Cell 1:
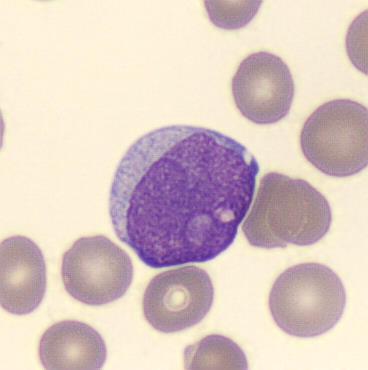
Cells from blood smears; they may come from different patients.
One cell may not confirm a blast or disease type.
Undifferentiated blast.
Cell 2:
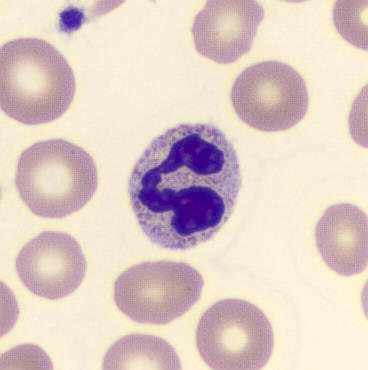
Neutrophil.
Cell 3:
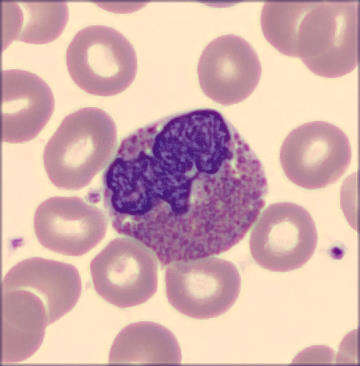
Eosinophil.